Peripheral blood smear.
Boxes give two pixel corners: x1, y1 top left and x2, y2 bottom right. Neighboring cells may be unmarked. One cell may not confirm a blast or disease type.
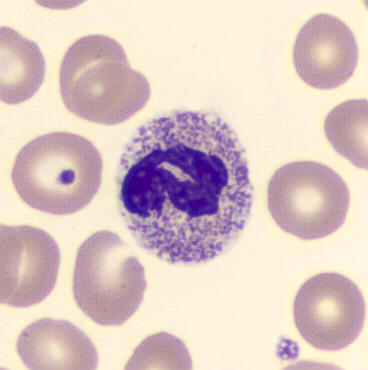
Neutrophil: x1=113 y1=107 x2=257 y2=268